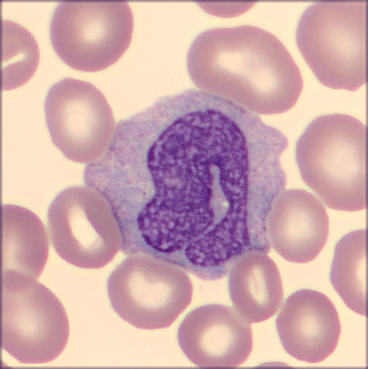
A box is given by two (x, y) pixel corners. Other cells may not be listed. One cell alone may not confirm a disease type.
Microscope photo of a blood film.
Monocyte: (84, 87)-(289, 281)